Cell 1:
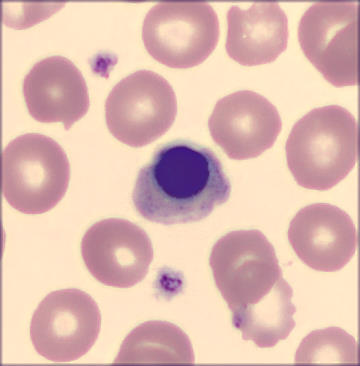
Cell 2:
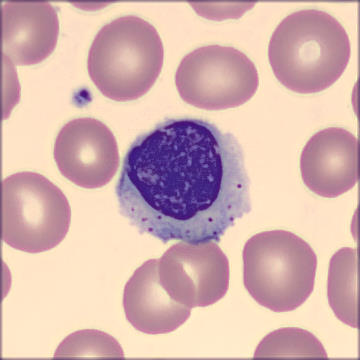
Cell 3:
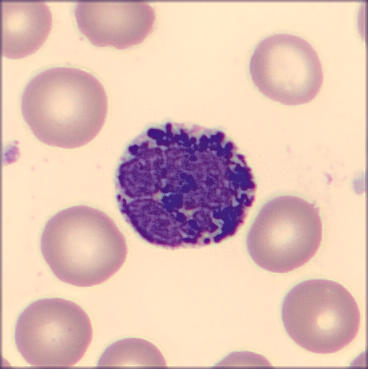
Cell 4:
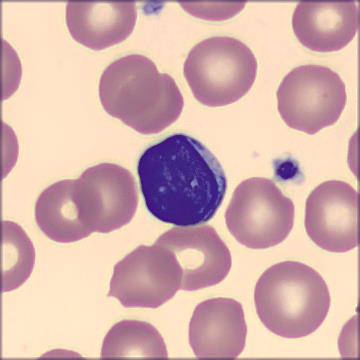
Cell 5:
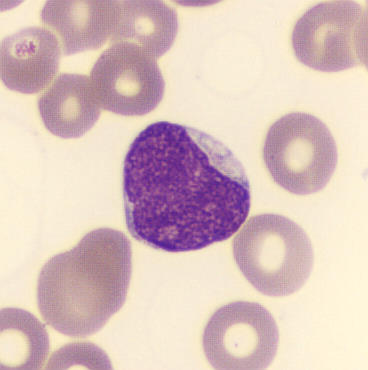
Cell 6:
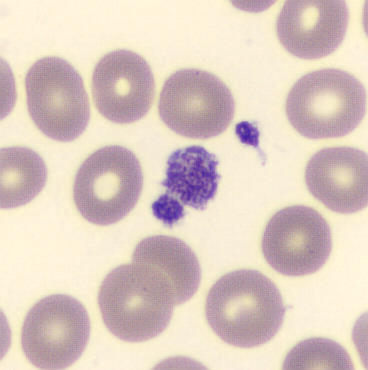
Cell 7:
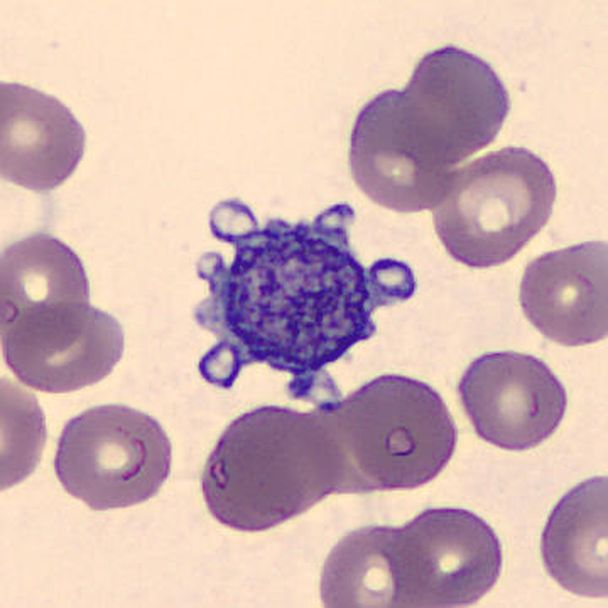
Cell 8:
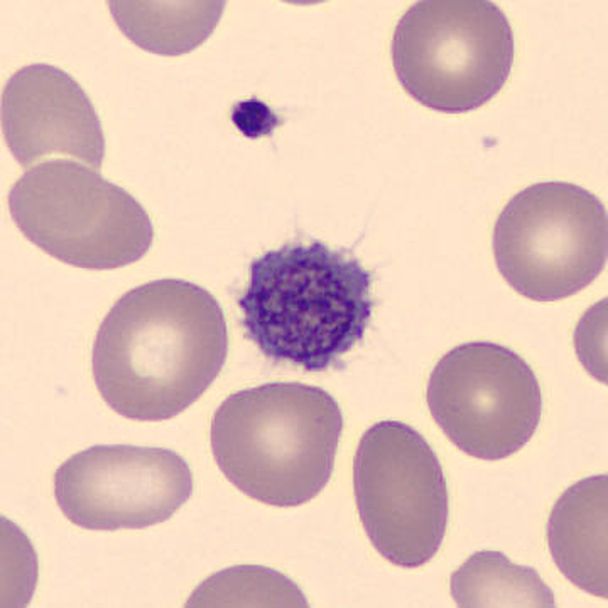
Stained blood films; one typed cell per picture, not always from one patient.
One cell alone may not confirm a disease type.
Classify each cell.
Cell 1: erythroblast
Cell 2: large granular lymphocyte
Cell 3: basophil
Cell 4: chronic lymphocytic leukemia cell
Cell 5: myeloblast
Cell 6: giant platelet
Cell 7: giant platelet
Cell 8: giant platelet